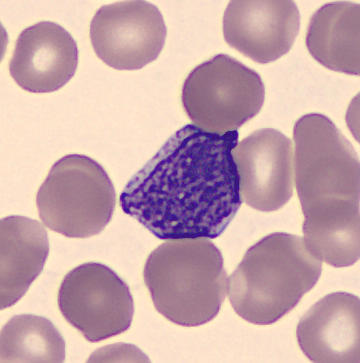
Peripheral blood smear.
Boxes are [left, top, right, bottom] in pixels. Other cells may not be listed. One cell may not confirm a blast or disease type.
Myelocyte: [120, 120, 243, 242]